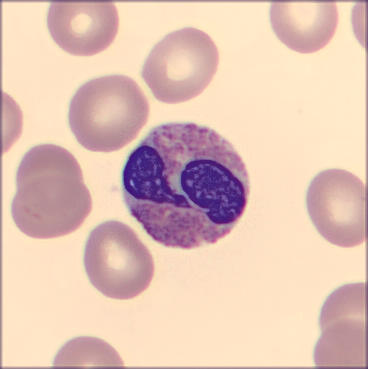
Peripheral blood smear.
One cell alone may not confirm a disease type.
Eosinophil.